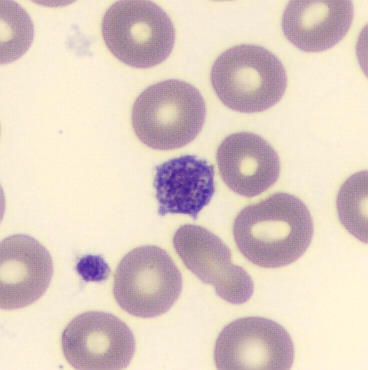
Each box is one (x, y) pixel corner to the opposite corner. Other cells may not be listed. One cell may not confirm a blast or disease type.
Microscope photo of a blood film.
Giant platelet: (150, 154) to (217, 221)